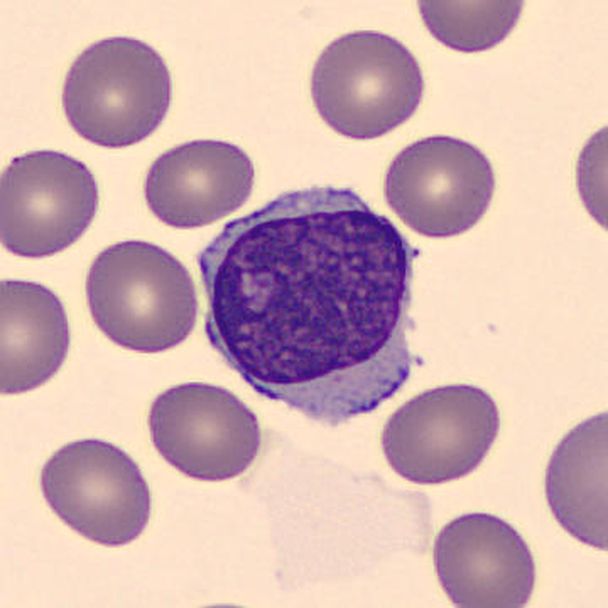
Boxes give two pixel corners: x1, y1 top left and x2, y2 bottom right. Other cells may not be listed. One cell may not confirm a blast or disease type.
Stained blood film.
Marginal zone lymphoma cell: x1=201 y1=178 x2=420 y2=427